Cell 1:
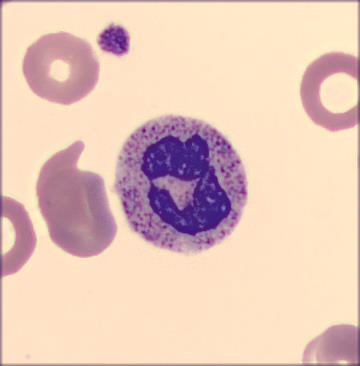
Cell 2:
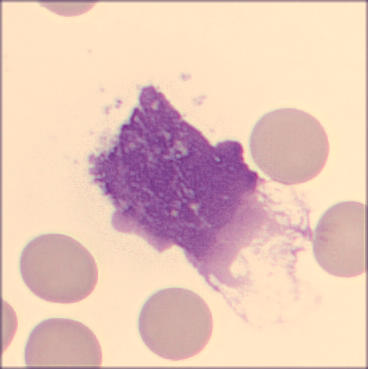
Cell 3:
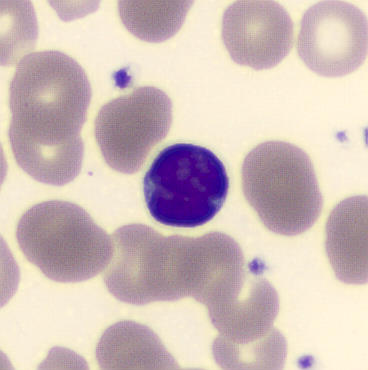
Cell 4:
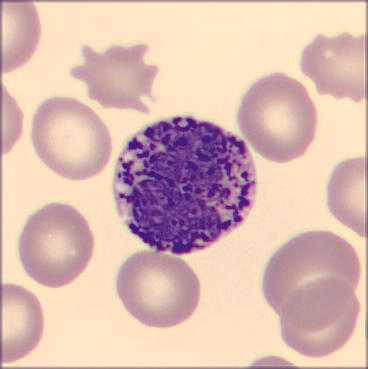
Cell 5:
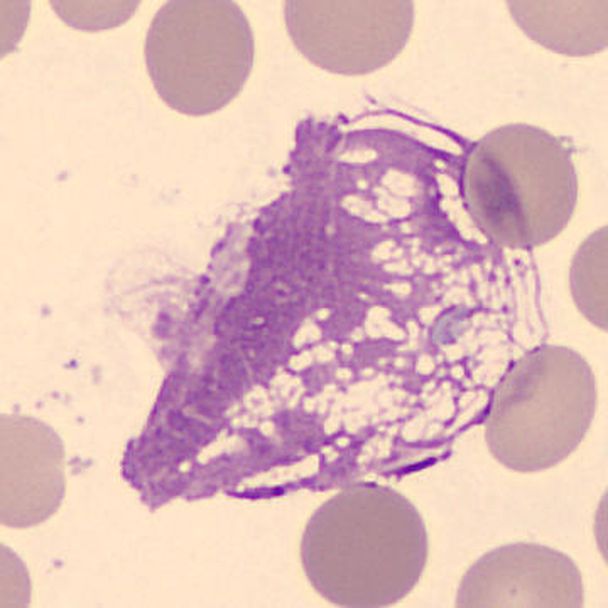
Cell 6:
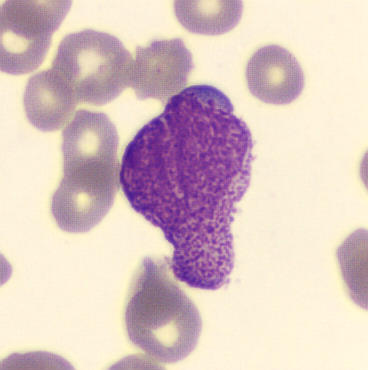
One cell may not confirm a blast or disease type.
Stained blood films; one typed cell per picture, not always from one patient.
Cell 1: neutrophil
Cell 2: lysed cell
Cell 3: chronic lymphocytic leukemia cell
Cell 4: basophil
Cell 5: lysed cell
Cell 6: acute promyelocytic leukemia (AML-M3) cell